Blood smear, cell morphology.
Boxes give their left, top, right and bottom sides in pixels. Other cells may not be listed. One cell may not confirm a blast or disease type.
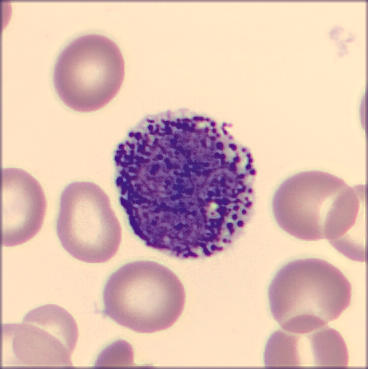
left=110, top=106, right=256, bottom=260: basophil